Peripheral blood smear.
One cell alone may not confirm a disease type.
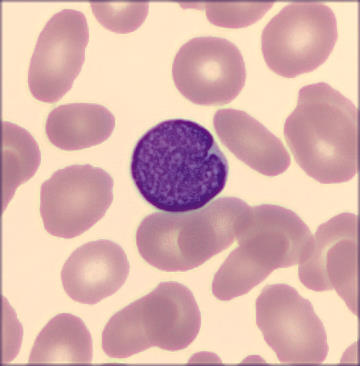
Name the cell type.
This is a lymphoblast.